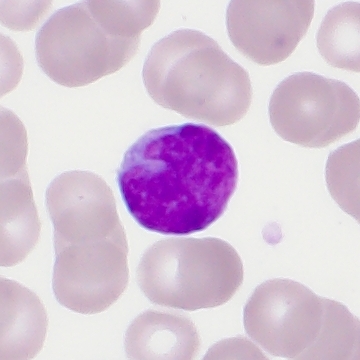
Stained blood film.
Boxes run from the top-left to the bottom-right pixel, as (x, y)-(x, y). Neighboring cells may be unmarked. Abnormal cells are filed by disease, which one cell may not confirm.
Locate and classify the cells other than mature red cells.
Follicular lymphoma cell: (113, 118)-(241, 236)